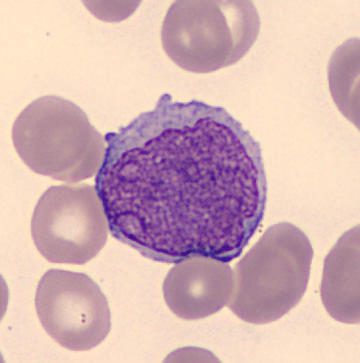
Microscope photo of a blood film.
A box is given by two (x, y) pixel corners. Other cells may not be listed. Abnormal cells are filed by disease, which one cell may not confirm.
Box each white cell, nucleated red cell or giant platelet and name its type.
Mantle cell lymphoma cell: (92, 94)-(270, 265)